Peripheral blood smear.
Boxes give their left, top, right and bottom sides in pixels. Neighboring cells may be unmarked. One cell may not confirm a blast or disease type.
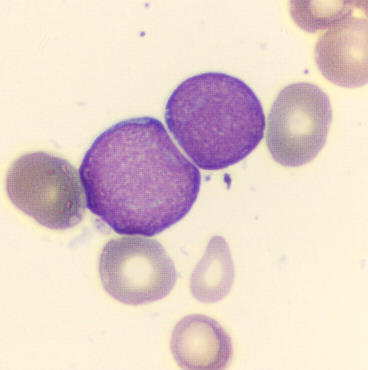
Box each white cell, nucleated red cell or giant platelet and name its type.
Lymphoblast: left=78, top=115, right=200, bottom=238
Lymphoblast: left=163, top=68, right=266, bottom=169